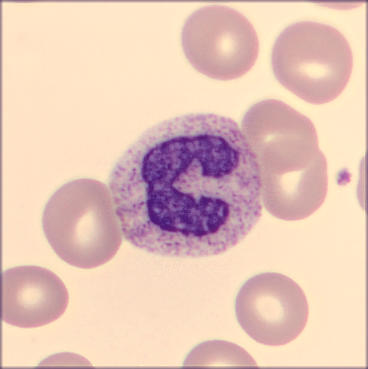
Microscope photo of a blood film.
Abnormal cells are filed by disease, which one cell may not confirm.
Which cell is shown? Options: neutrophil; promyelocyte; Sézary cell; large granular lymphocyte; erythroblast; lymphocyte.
Neutrophil.